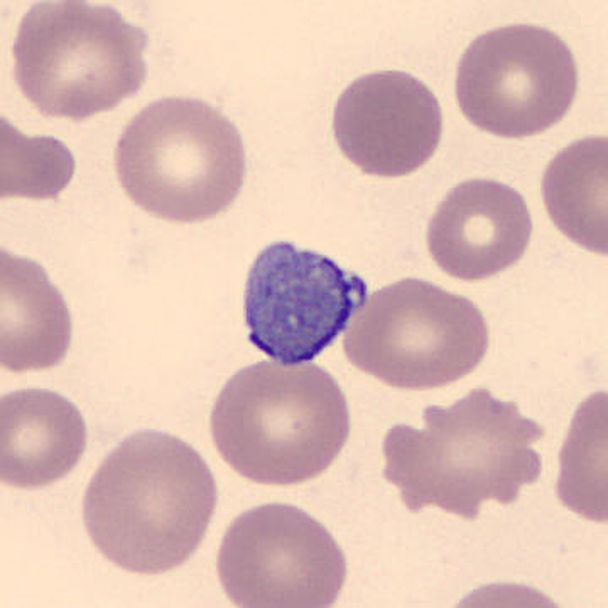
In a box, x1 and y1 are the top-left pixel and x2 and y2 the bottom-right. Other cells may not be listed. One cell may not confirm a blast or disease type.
Stained blood film.
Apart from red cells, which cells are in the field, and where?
Giant platelet: x1=243 y1=238 x2=364 y2=362